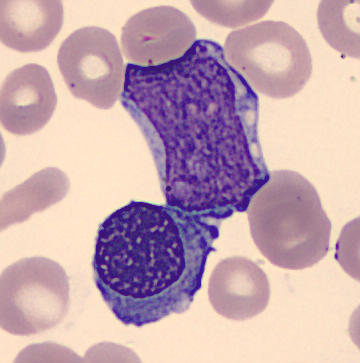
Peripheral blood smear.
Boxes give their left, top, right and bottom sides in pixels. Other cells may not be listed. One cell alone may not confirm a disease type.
Erythroblast: left=80, top=197, right=210, bottom=308
Myeloblast: left=119, top=39, right=268, bottom=220